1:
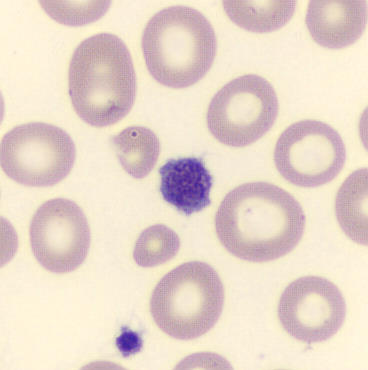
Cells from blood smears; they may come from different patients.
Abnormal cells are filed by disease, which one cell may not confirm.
Giant platelet.
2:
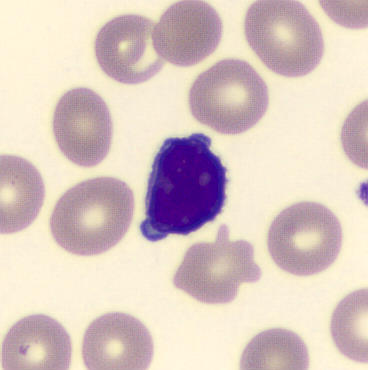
Lymphocyte.
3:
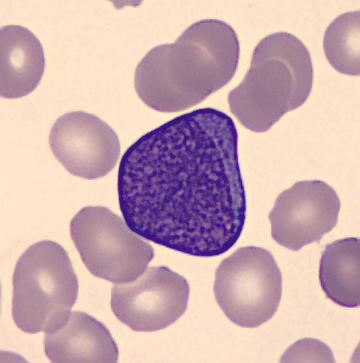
Myeloblast.
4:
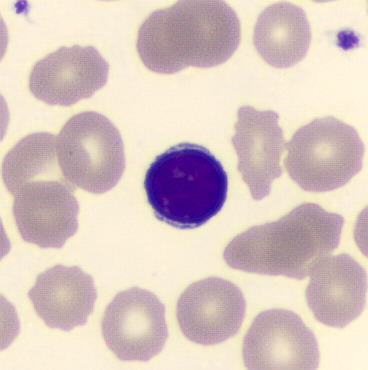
Chronic lymphocytic leukemia cell.
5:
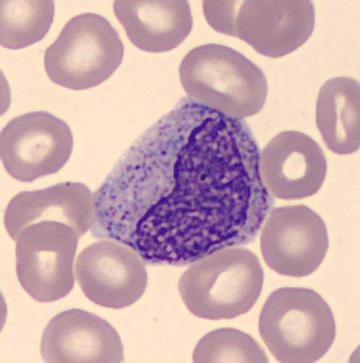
Myelocyte.
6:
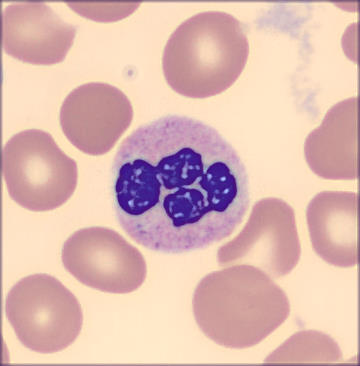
Neutrophil.